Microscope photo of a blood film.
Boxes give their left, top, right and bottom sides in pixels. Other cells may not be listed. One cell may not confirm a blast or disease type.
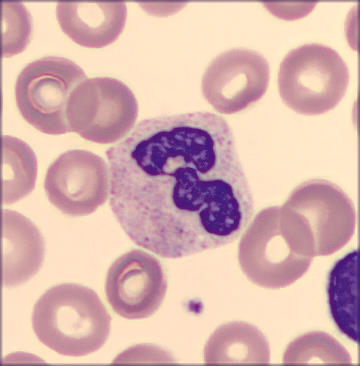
Neutrophil: left=104, top=110, right=252, bottom=260